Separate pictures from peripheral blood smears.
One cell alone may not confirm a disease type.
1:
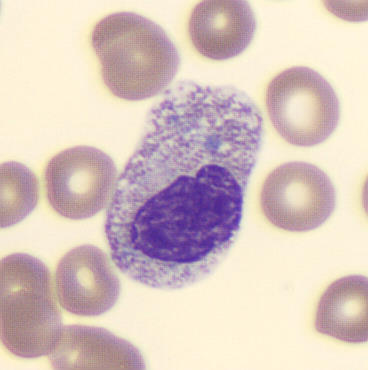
Metamyelocyte.
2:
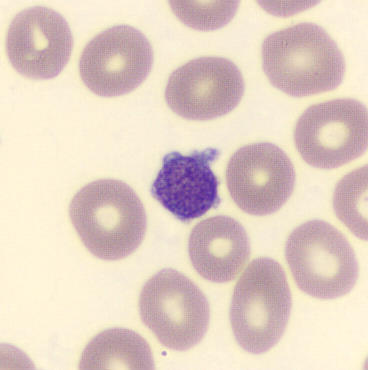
Giant platelet.
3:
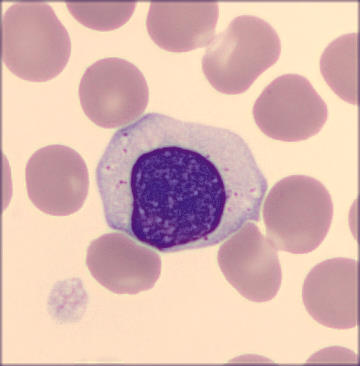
Large granular lymphocyte.
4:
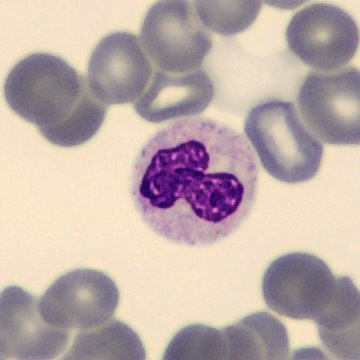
Neutrophil.
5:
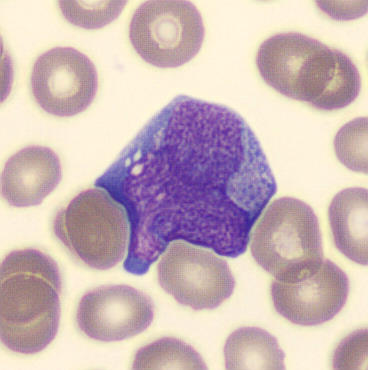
Myeloblast.
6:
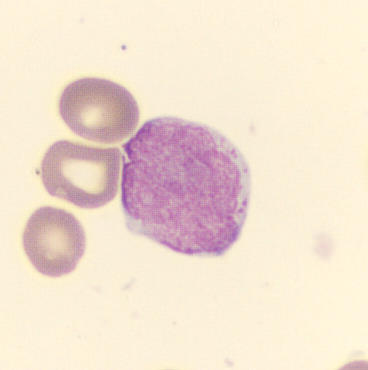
Acute promyelocytic leukemia (AML-M3) cell.